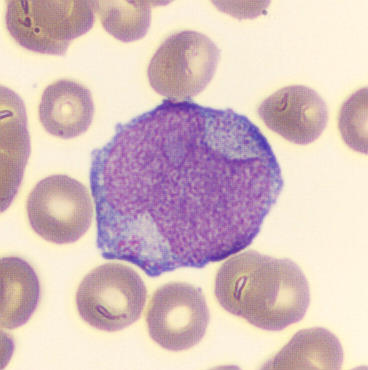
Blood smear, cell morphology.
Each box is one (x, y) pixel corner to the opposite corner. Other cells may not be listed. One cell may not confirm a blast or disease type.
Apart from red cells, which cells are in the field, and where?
Acute promyelocytic leukemia (AML-M3) cell: (86, 89) to (287, 276)